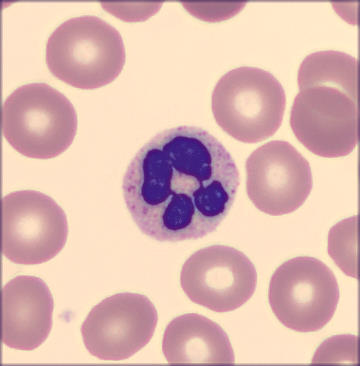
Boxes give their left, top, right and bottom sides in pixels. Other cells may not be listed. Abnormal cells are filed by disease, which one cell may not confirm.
Stained blood film.
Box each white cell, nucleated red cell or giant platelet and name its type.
Neutrophil: left=122, top=123, right=238, bottom=245